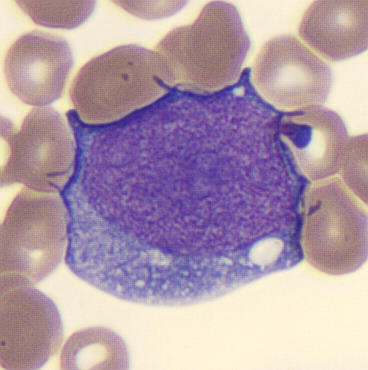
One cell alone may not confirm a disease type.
Stained blood film.
Monoblast.